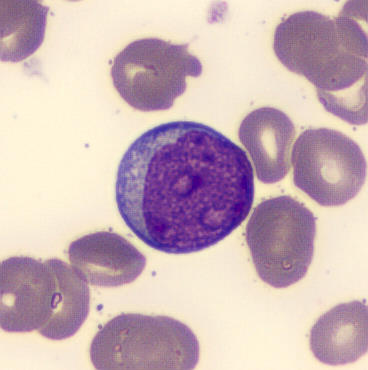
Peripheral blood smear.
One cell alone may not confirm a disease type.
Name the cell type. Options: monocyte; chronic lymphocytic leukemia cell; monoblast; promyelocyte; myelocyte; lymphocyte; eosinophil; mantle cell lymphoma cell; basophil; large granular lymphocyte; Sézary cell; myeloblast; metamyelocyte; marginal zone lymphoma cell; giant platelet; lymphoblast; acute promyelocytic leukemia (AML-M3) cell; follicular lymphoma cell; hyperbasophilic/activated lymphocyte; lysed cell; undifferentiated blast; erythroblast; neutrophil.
This is a monoblast.